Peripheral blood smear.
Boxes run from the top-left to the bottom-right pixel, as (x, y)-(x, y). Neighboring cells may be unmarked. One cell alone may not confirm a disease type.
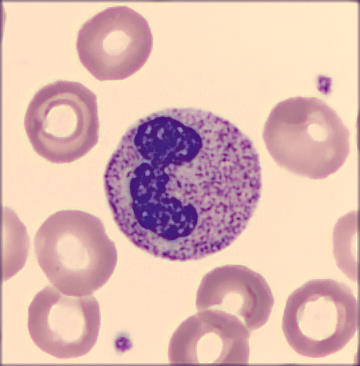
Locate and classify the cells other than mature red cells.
Neutrophil: (102, 105)-(262, 262)